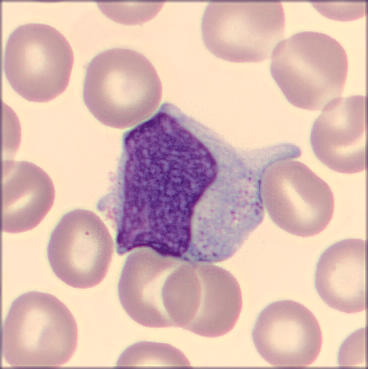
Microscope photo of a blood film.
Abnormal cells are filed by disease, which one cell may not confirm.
Large granular lymphocyte.